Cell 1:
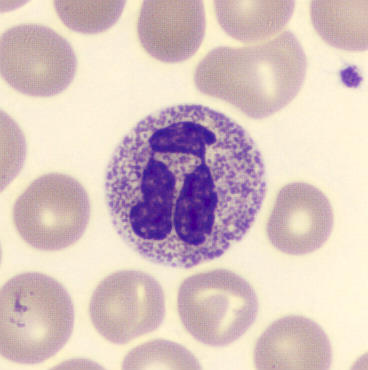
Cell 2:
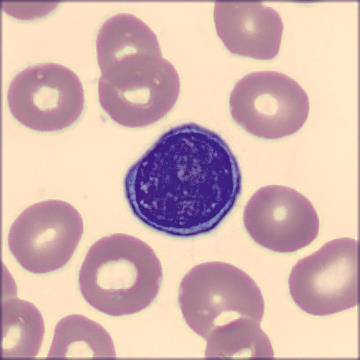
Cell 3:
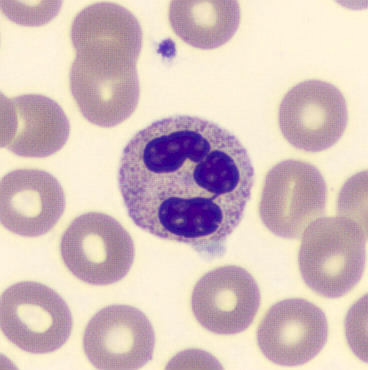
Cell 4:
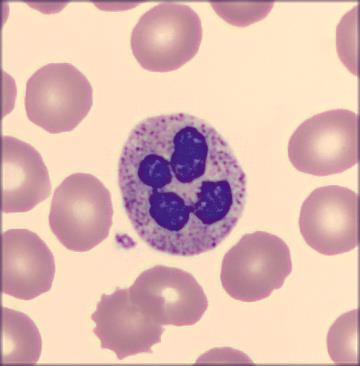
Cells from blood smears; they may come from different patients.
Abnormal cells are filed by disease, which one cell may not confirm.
Cell 1: neutrophil
Cell 2: mantle cell lymphoma cell
Cell 3: neutrophil
Cell 4: neutrophil